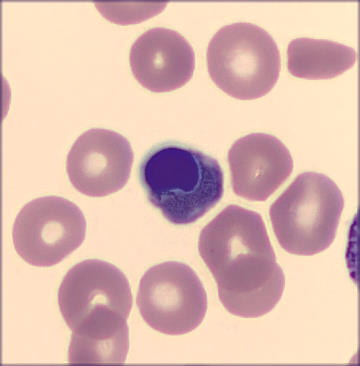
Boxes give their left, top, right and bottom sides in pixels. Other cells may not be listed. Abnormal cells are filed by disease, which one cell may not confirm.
Peripheral blood smear.
Erythroblast: left=136, top=142, right=225, bottom=224